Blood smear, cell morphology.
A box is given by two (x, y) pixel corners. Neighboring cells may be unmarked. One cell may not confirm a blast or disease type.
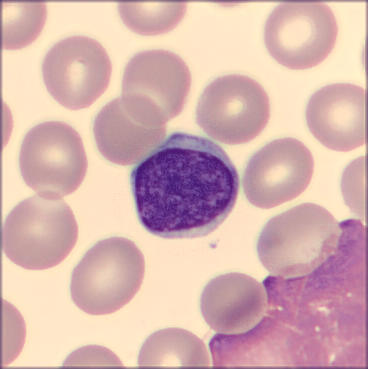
(129, 131)-(240, 240): chronic lymphocytic leukemia cell
(224, 201)-(362, 368): lysed cell